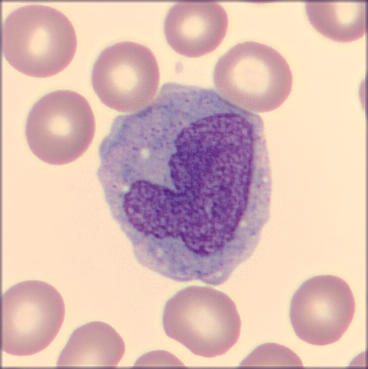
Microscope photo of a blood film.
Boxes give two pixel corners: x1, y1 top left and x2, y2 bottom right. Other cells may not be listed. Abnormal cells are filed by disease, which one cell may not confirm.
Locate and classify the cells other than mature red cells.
Monocyte: x1=96 y1=81 x2=274 y2=286